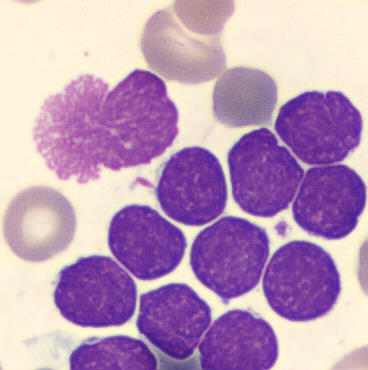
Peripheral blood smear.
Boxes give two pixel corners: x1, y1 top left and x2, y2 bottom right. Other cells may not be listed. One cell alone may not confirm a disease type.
Lysed cell: x1=25 y1=39 x2=180 y2=181
Follicular lymphoma cell: x1=51 y1=253 x2=137 y2=328
Follicular lymphoma cell: x1=106 y1=201 x2=186 y2=281
Follicular lymphoma cell: x1=152 y1=130 x2=239 y2=224
Follicular lymphoma cell: x1=202 y1=217 x2=282 y2=292
Follicular lymphoma cell: x1=228 y1=106 x2=286 y2=207
Follicular lymphoma cell: x1=254 y1=234 x2=348 y2=324
Follicular lymphoma cell: x1=274 y1=88 x2=364 y2=165
Follicular lymphoma cell: x1=284 y1=157 x2=357 y2=234
9 cells are marked: follicular lymphoma cell (8) and lysed cell (1).